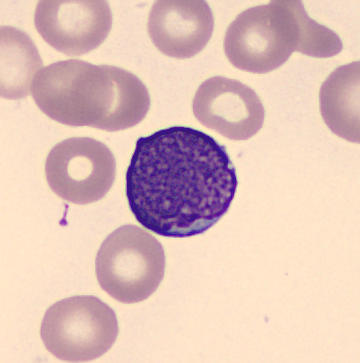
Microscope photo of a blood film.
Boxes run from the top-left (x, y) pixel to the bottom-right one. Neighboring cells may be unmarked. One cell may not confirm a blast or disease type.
Lymphoblast: (123, 124) to (238, 238)